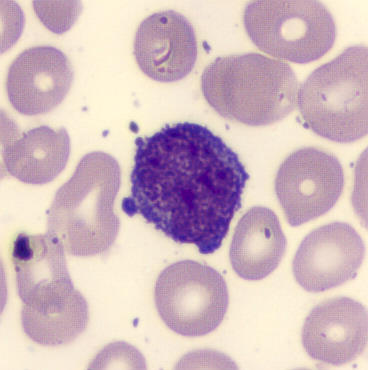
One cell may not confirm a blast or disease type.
Microscope photo of a blood film.
Classified as a lymphoblast.